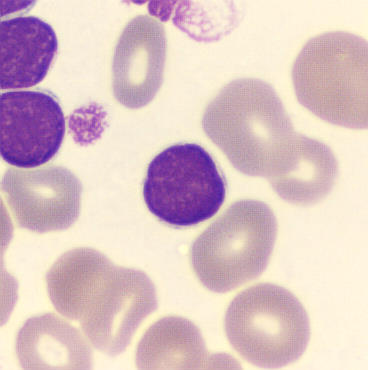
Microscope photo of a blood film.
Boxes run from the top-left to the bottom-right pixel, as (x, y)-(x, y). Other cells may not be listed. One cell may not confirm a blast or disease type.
(141, 138)-(227, 228): follicular lymphoma cell